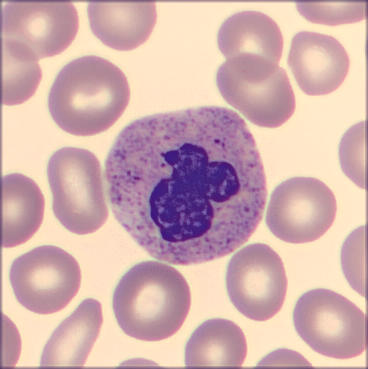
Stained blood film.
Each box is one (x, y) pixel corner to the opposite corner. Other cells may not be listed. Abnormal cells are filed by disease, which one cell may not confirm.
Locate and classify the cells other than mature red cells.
Neutrophil: (103, 105) to (268, 266)